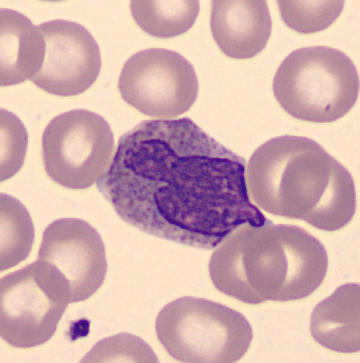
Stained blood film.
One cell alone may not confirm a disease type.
The cell is a metamyelocyte.